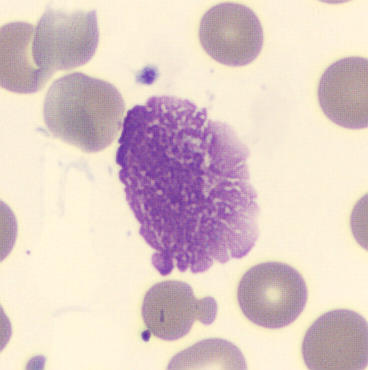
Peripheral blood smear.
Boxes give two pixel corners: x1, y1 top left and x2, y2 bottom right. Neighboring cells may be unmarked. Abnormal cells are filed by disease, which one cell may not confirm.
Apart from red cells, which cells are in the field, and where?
Lysed cell: x1=114 y1=92 x2=261 y2=277